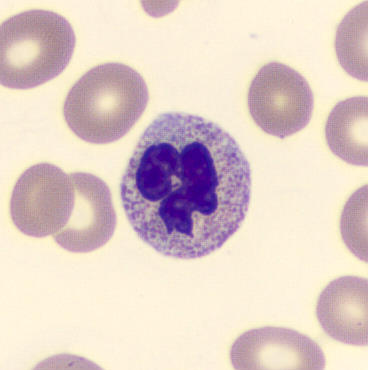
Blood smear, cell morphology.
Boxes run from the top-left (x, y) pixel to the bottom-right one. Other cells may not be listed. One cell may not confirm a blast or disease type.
Neutrophil: (118, 109) to (256, 262)